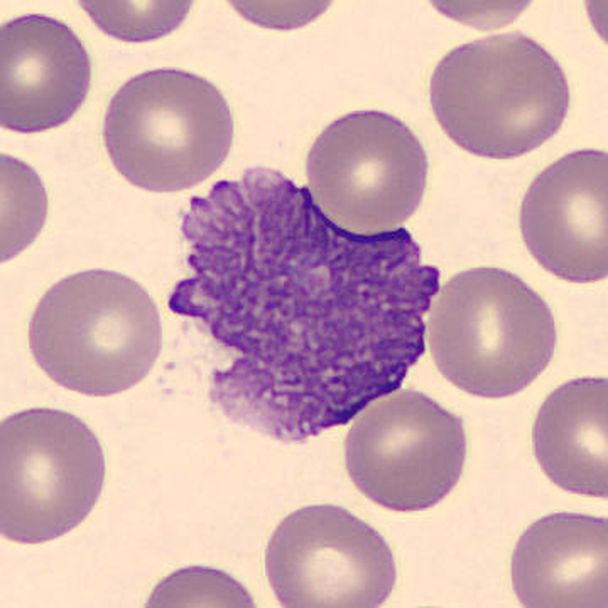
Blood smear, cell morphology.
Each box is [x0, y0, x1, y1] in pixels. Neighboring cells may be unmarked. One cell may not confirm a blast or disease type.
Lysed cell: [168, 168, 442, 443]